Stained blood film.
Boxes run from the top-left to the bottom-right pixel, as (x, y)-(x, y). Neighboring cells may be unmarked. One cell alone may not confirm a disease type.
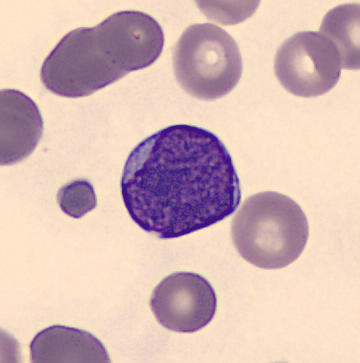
(118, 123)-(242, 239): lymphoblast